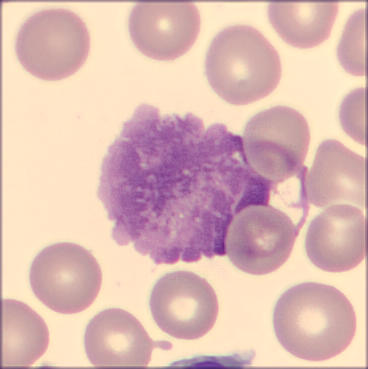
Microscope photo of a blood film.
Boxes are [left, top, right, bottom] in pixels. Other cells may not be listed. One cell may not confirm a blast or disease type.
[97, 107, 265, 266]: lysed cell